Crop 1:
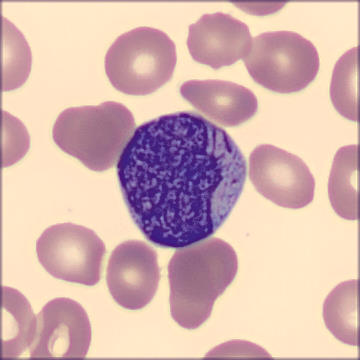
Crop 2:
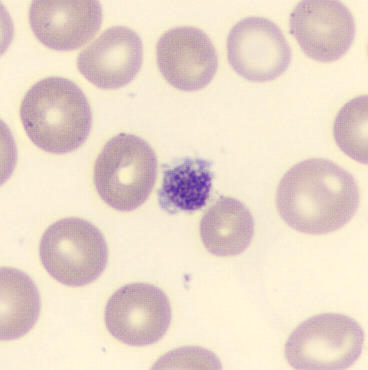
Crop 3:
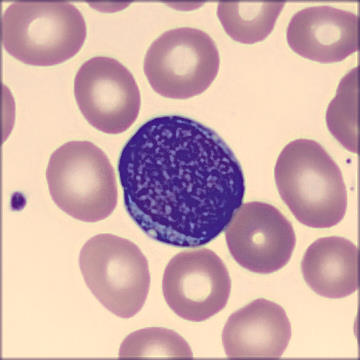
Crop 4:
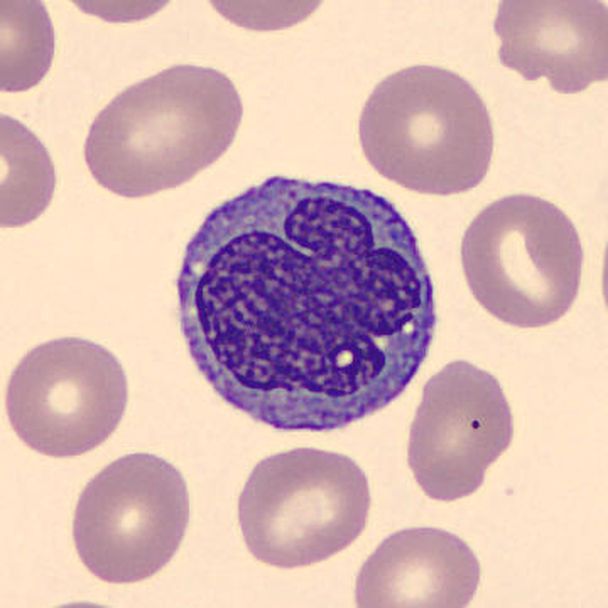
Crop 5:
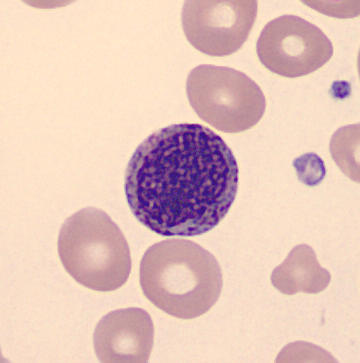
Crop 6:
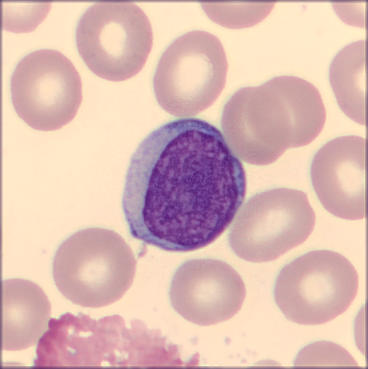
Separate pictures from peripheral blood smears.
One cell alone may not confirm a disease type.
Crop 1: acute promyelocytic leukemia (AML-M3) cell
Crop 2: giant platelet
Crop 3: lymphoblast
Crop 4: monocyte
Crop 5: myelocyte
Crop 6: lymphocyte